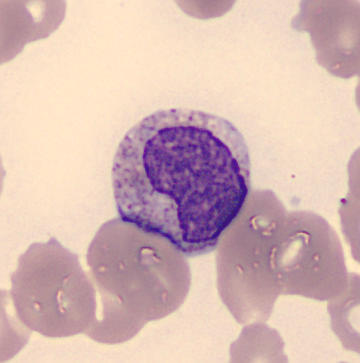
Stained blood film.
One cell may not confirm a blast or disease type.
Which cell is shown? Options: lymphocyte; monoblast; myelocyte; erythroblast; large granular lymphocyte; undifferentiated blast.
This is a myelocyte.